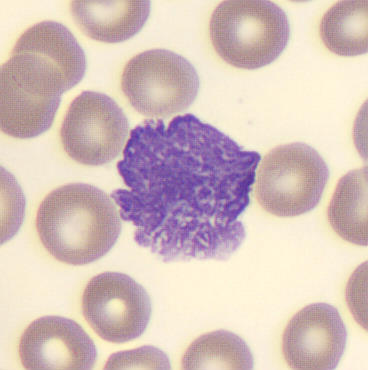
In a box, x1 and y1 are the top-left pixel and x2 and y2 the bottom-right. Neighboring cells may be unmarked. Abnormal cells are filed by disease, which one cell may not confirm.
Microscope photo of a blood film.
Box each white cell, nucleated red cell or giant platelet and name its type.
Lysed cell: x1=109 y1=109 x2=263 y2=266